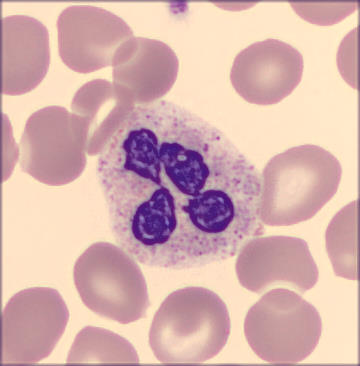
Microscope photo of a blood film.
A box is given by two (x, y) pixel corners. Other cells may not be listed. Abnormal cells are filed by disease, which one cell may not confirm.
Neutrophil: (95, 100)-(260, 271)